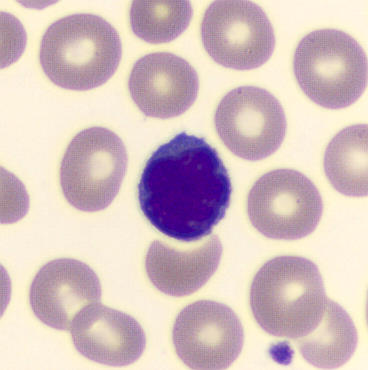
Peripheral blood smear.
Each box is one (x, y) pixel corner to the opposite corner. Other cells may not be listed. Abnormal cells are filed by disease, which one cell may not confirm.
Lymphocyte: (134, 129) to (234, 241)